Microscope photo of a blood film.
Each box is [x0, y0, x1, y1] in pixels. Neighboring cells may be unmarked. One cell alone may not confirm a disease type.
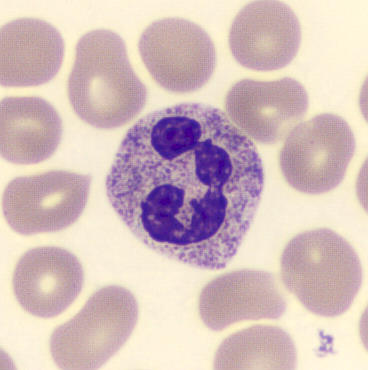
Neutrophil: [103, 101, 266, 271]